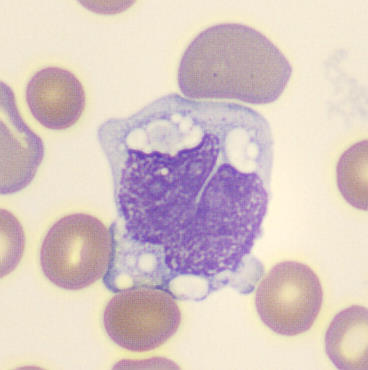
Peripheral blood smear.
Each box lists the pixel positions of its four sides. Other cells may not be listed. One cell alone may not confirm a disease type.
left=94, top=87, right=275, bottom=304: monocyte